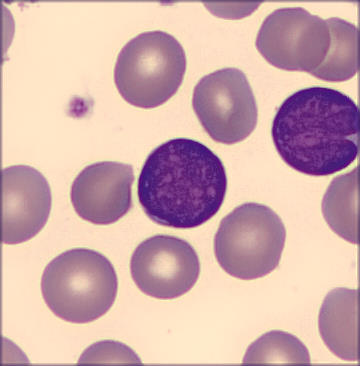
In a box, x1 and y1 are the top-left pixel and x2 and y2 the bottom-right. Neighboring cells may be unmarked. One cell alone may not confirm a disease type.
Blood smear, cell morphology.
x1=137 y1=135 x2=227 y2=228: follicular lymphoma cell
x1=270 y1=84 x2=357 y2=178: follicular lymphoma cell